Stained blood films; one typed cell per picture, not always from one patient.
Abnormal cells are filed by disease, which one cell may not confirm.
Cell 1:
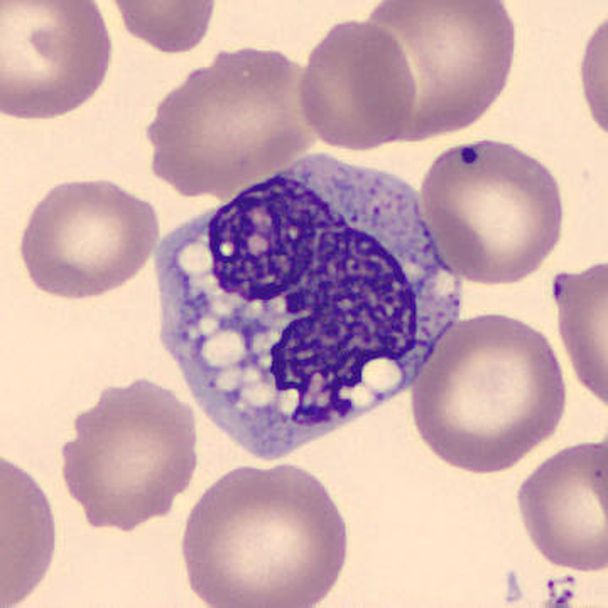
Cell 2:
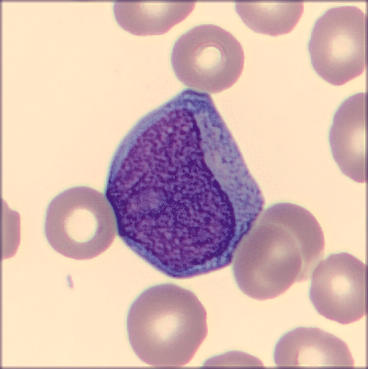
Cell 1: monocyte
Cell 2: myeloblast